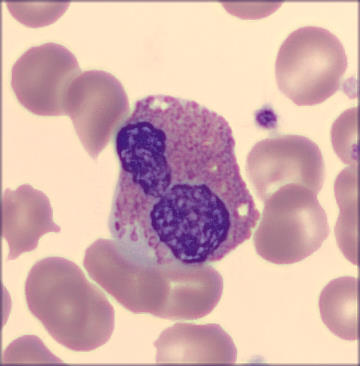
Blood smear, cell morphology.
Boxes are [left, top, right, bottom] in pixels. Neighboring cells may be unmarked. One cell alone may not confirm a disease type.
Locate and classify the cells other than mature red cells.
Eosinophil: [109, 93, 256, 269]